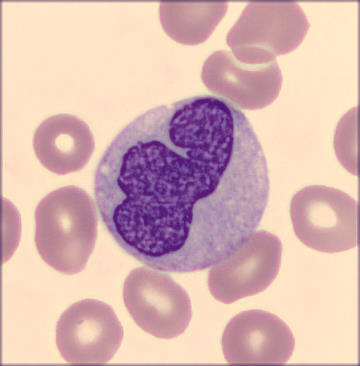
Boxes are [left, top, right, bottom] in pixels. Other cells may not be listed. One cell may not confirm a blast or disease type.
Blood smear, cell morphology.
[90, 95, 271, 274]: monocyte